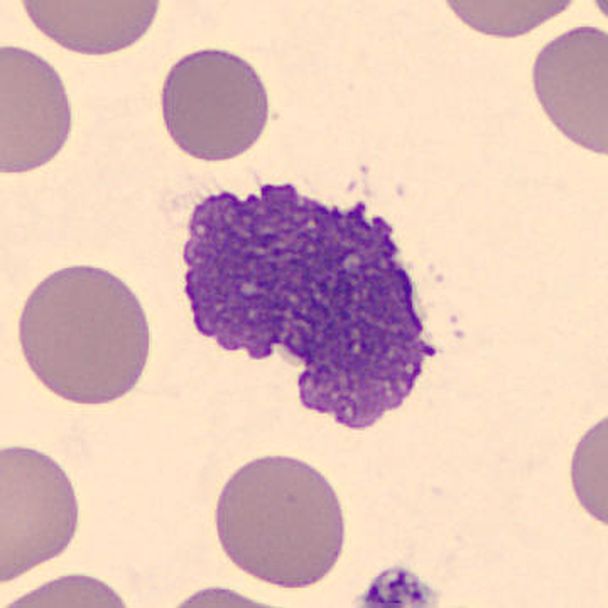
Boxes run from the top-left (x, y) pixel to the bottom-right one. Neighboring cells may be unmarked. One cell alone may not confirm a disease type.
Blood smear, cell morphology.
(184, 178) to (431, 431): lysed cell